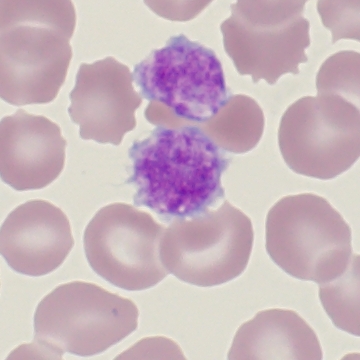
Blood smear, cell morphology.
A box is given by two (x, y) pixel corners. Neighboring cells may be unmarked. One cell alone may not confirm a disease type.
Giant platelet: (125, 120)-(228, 217)
Giant platelet: (132, 33)-(229, 124)